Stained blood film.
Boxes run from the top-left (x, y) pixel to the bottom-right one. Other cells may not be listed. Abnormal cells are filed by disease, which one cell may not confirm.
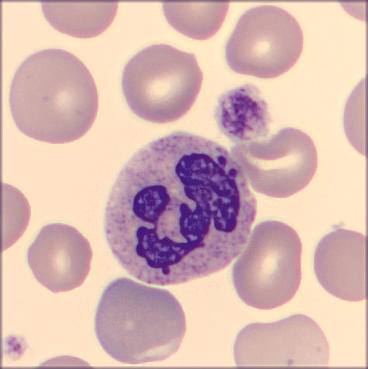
Neutrophil: (100, 131) to (255, 287)